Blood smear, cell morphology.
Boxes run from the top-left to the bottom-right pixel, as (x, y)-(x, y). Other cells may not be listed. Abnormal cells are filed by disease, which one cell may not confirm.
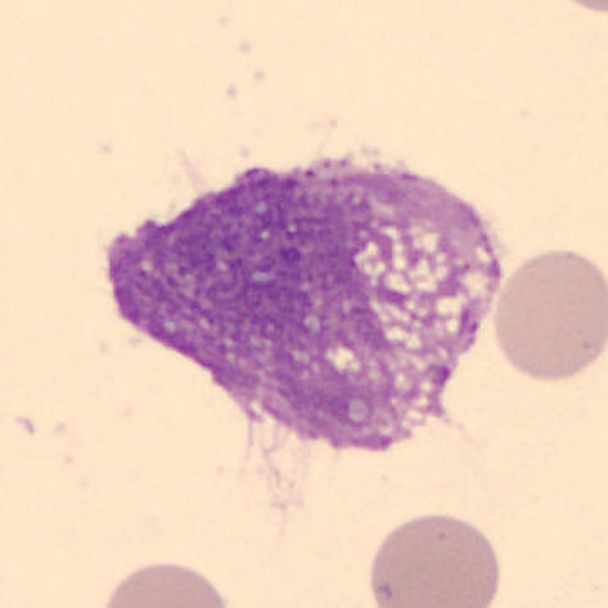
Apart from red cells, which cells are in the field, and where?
Lysed cell: (114, 144)-(500, 457)